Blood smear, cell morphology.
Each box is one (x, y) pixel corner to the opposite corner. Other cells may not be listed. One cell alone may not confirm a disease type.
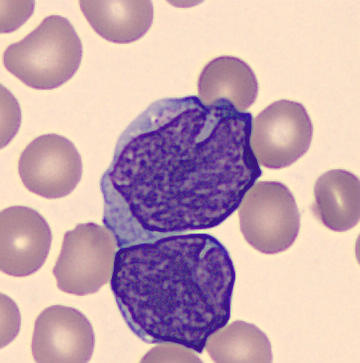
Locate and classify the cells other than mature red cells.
Lymphoblast: (99, 95) to (261, 244)
Lymphoblast: (108, 230) to (236, 351)